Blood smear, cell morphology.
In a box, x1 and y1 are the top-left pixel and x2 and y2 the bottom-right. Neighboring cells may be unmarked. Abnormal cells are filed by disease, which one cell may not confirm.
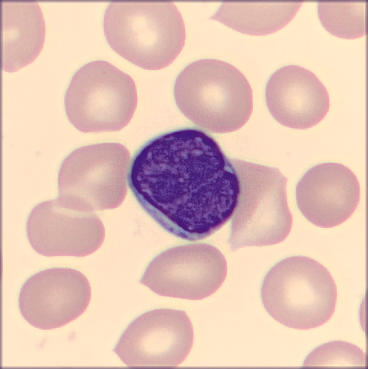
x1=128 y1=125 x2=241 y2=240: Sézary cell